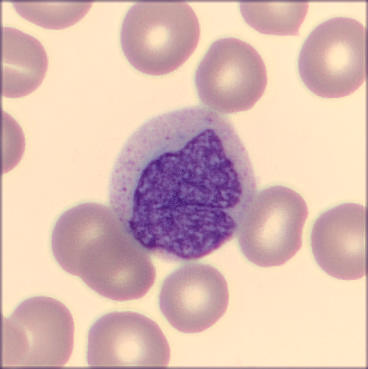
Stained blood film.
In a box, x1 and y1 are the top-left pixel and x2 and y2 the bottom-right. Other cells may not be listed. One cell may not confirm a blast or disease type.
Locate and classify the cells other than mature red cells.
Monocyte: x1=107 y1=107 x2=256 y2=262